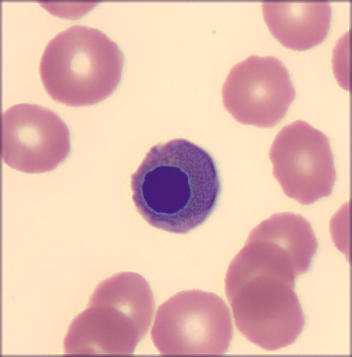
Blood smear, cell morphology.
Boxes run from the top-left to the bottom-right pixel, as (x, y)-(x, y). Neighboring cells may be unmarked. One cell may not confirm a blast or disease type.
(129, 136)-(222, 234): erythroblast